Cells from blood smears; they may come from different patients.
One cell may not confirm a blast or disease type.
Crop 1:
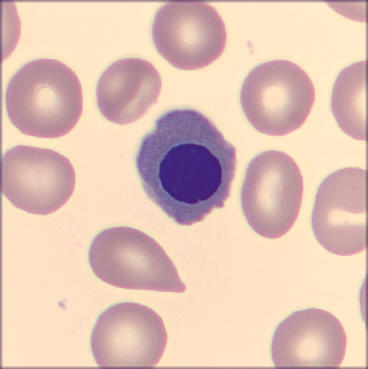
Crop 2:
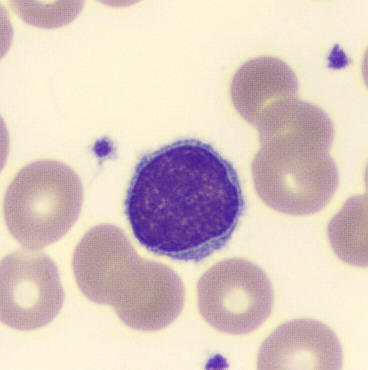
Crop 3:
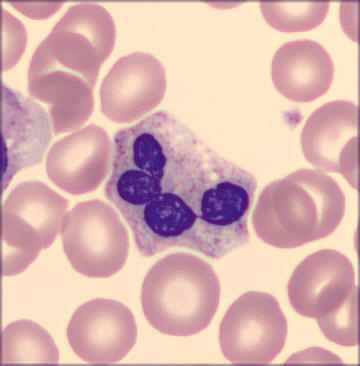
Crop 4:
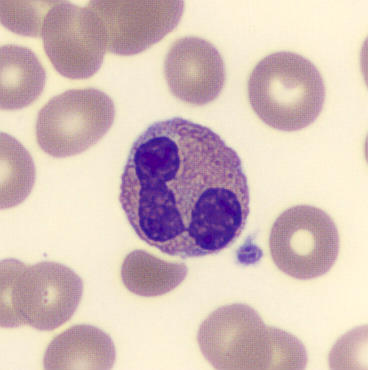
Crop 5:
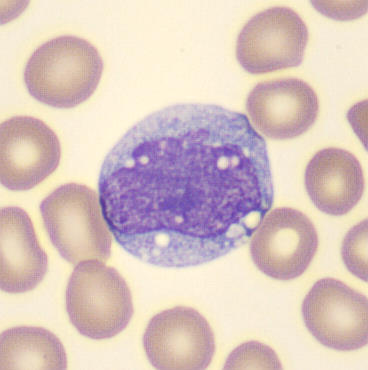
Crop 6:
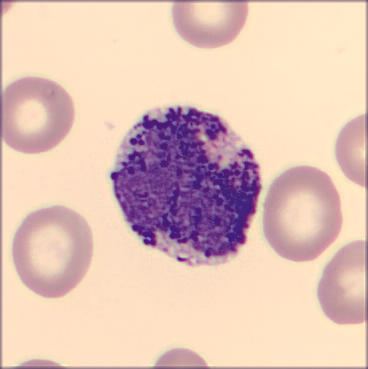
Crop 1: erythroblast
Crop 2: marginal zone lymphoma cell
Crop 3: neutrophil
Crop 4: eosinophil
Crop 5: monocyte
Crop 6: basophil